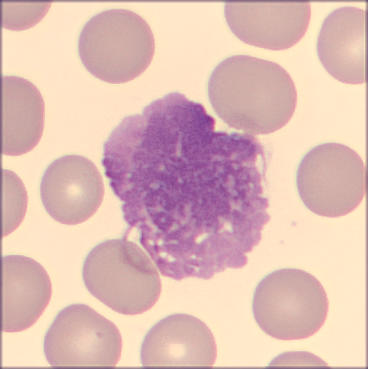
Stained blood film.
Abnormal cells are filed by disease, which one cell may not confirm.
This is a lysed cell.